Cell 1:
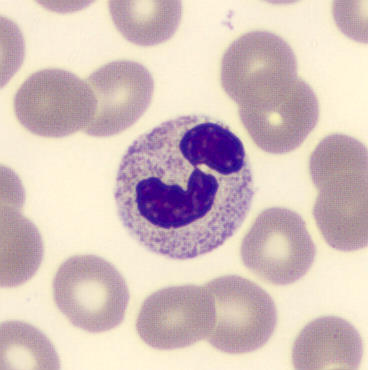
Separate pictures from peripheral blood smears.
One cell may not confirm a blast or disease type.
Neutrophil.
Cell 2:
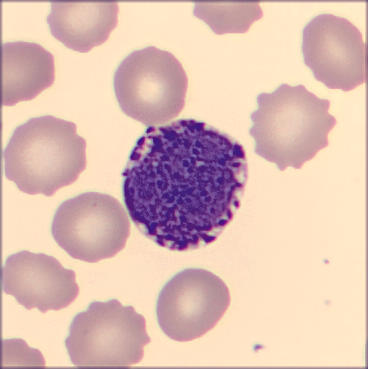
Basophil.
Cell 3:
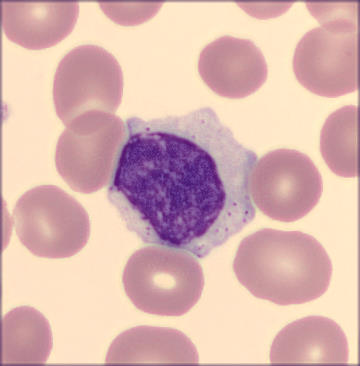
Large granular lymphocyte.
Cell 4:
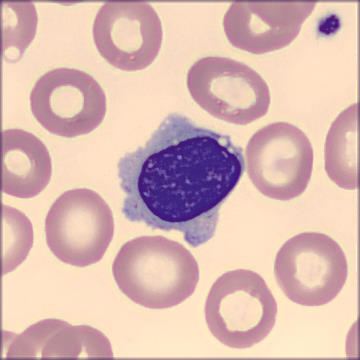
Large granular lymphocyte.
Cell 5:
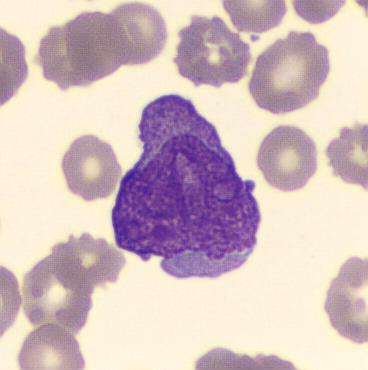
Acute promyelocytic leukemia (AML-M3) cell.
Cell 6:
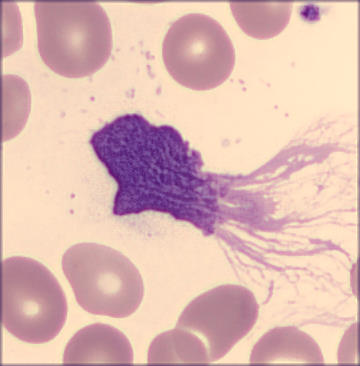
Lysed cell.